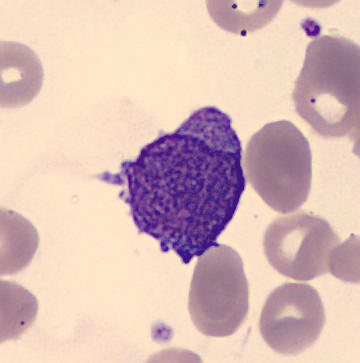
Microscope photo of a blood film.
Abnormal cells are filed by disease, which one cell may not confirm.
Acute promyelocytic leukemia (AML-M3) cell.